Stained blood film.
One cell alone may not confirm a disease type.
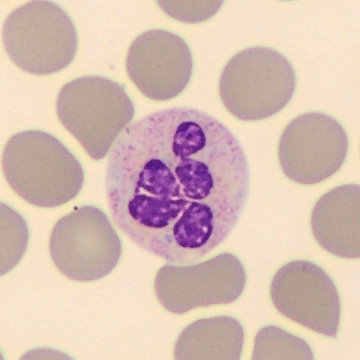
Cell type: neutrophil.